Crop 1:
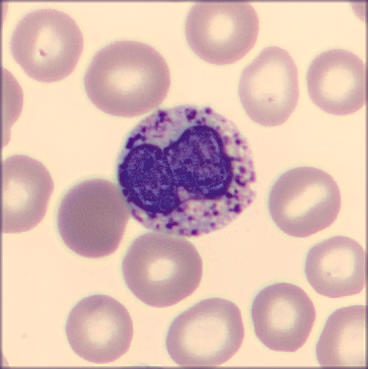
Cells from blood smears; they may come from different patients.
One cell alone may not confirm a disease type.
Basophil.
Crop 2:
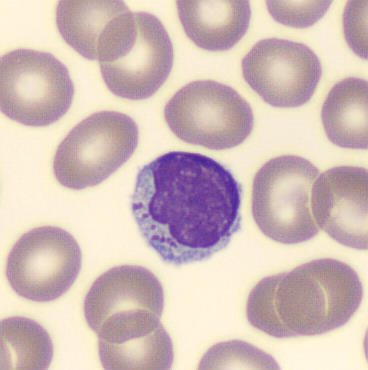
Large granular lymphocyte.